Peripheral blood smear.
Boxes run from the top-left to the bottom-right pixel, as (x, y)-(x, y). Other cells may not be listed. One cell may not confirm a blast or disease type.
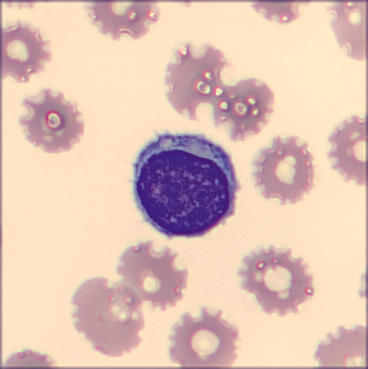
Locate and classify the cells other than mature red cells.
Lymphocyte: (129, 129)-(240, 240)